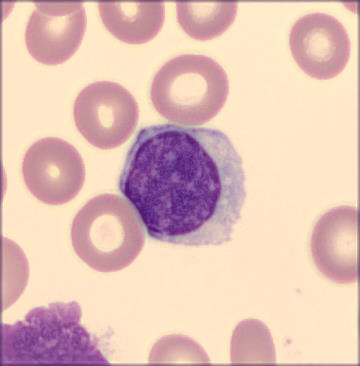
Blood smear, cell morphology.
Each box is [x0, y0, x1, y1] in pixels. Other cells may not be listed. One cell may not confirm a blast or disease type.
Lysed cell: [10, 291, 112, 366]
Chronic lymphocytic leukemia cell: [118, 122, 247, 249]